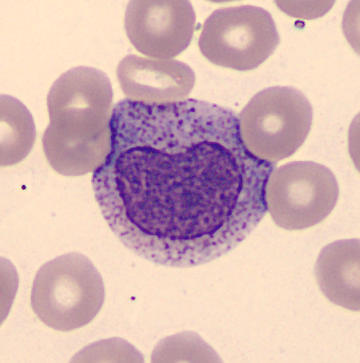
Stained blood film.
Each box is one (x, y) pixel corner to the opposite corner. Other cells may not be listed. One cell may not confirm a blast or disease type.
(88, 95) to (273, 270): myelocyte